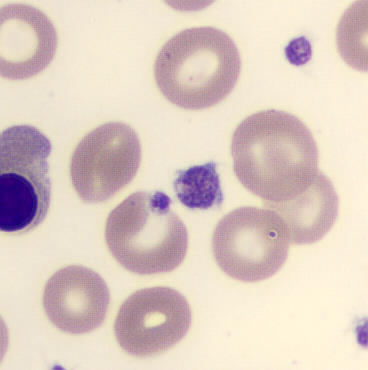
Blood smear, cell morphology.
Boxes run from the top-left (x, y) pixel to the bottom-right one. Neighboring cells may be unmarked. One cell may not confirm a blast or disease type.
Giant platelet: (167, 120) to (221, 233)